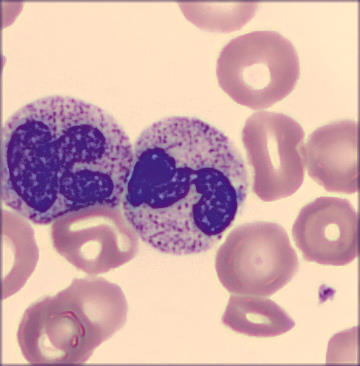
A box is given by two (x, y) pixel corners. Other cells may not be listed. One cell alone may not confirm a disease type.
Microscope photo of a blood film.
Neutrophil: (122, 115)-(249, 259)